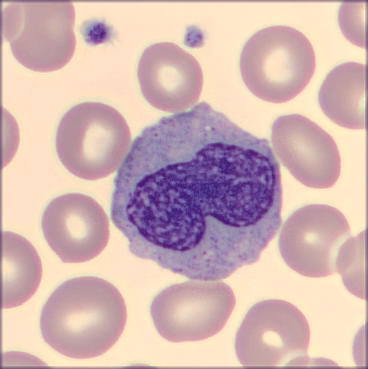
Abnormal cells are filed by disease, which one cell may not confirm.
Microscope photo of a blood film.
Classified as a monocyte.